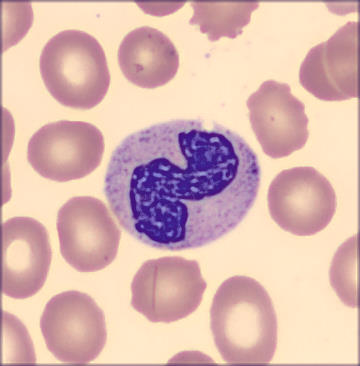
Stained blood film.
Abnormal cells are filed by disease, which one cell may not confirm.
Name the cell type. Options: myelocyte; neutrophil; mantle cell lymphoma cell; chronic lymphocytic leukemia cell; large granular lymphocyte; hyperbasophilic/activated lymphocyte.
The cell is a neutrophil.